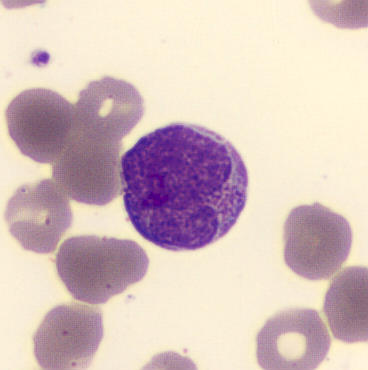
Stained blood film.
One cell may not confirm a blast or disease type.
Acute promyelocytic leukemia (AML-M3) cell.